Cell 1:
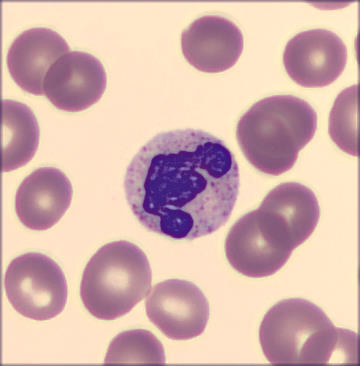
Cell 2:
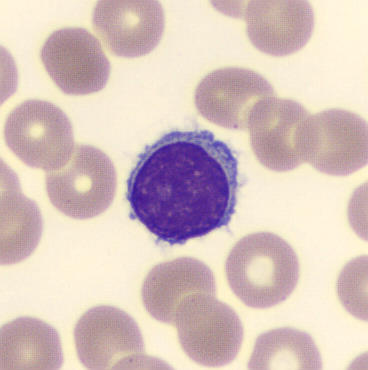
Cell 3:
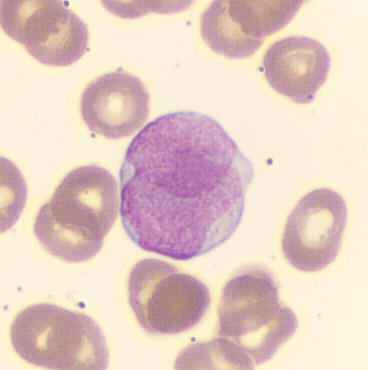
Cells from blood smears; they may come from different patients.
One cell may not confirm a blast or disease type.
Cell 1: neutrophil
Cell 2: marginal zone lymphoma cell
Cell 3: acute promyelocytic leukemia (AML-M3) cell